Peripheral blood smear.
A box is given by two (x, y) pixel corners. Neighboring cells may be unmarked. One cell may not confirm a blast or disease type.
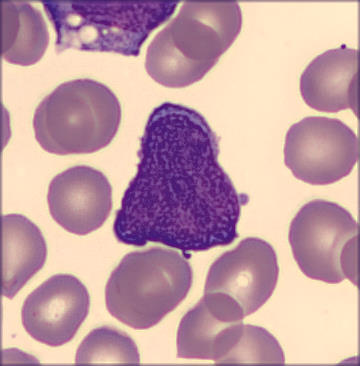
(113, 100)-(240, 255): acute promyelocytic leukemia (AML-M3) cell